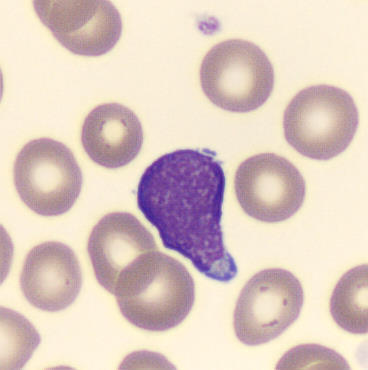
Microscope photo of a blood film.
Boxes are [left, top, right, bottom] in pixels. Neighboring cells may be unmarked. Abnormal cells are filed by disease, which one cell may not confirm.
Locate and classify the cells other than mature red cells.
Lymphoblast: [134, 142, 237, 284]